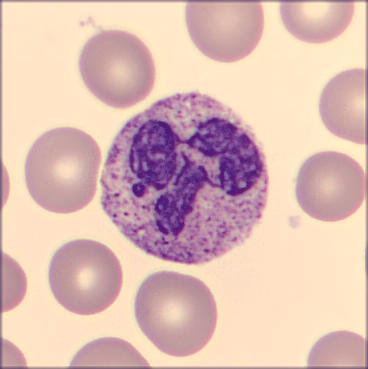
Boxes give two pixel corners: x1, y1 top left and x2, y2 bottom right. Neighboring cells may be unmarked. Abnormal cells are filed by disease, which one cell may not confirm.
Peripheral blood smear.
Neutrophil: x1=97 y1=88 x2=271 y2=266